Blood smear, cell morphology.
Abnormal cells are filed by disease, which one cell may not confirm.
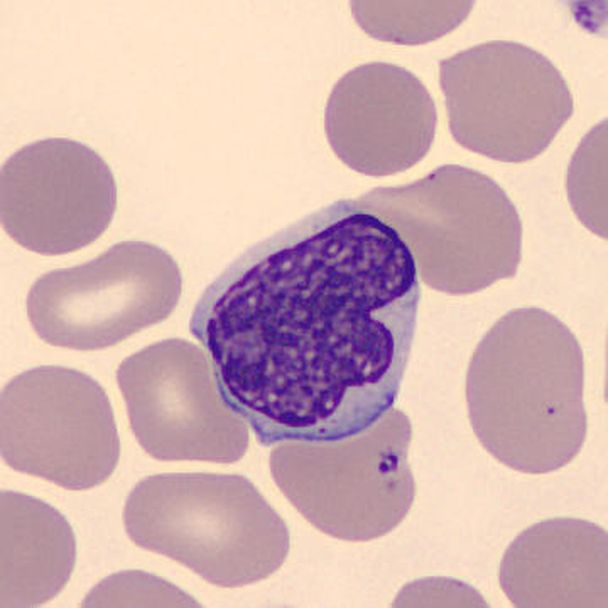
Classified as a monocyte.